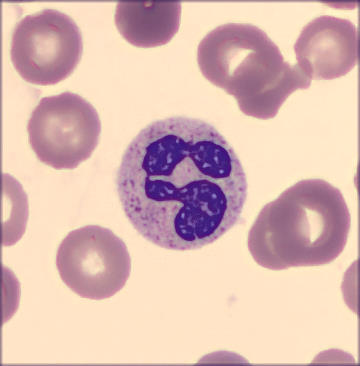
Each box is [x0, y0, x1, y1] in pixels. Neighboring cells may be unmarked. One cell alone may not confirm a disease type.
Peripheral blood smear.
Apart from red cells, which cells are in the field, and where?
Neutrophil: [115, 115, 250, 253]